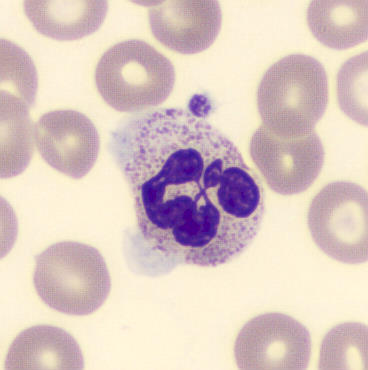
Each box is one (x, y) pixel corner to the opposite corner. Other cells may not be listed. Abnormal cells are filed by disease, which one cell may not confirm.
Peripheral blood smear.
(107, 103) to (264, 275): neutrophil